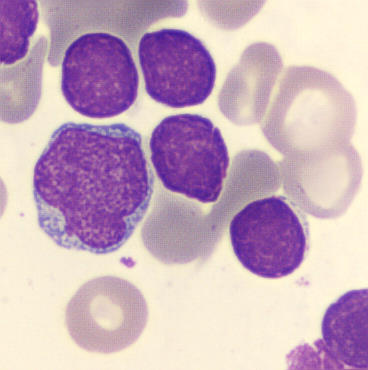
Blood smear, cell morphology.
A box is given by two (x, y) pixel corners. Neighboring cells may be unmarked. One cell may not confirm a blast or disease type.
5 cells are marked: follicular lymphoma cell (4) and monocyte (1).
Monocyte: (20, 109)-(134, 253)
Follicular lymphoma cell: (58, 31)-(139, 119)
Follicular lymphoma cell: (143, 16)-(259, 110)
Follicular lymphoma cell: (148, 98)-(242, 205)
Follicular lymphoma cell: (227, 196)-(309, 279)